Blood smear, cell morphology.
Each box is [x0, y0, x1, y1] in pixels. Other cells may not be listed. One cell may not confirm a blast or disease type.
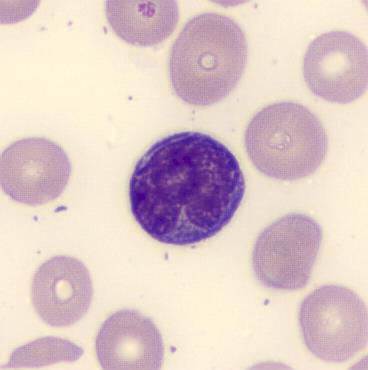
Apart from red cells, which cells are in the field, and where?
Lymphoblast: [126, 127, 247, 249]